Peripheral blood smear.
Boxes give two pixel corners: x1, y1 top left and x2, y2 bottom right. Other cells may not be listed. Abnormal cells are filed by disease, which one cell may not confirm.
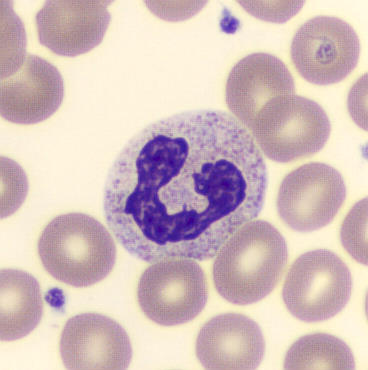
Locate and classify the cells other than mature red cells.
Neutrophil: x1=102 y1=106 x2=269 y2=261